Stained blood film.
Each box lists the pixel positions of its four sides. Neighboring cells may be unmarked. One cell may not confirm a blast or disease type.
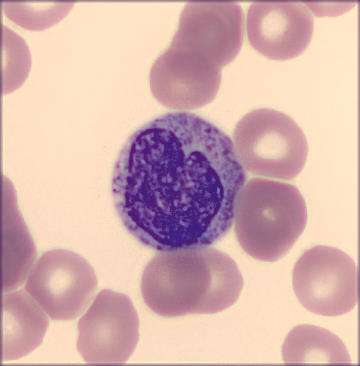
left=111, top=108, right=244, bottom=254: neutrophil